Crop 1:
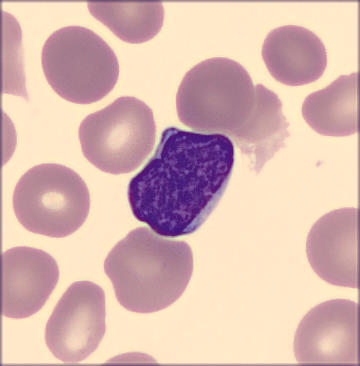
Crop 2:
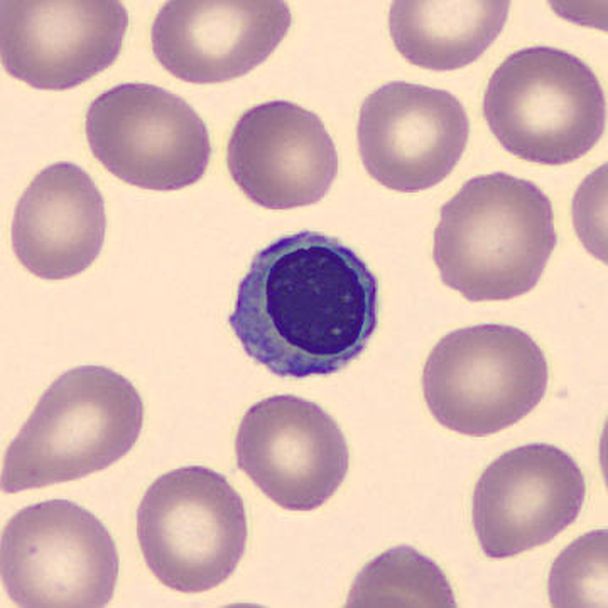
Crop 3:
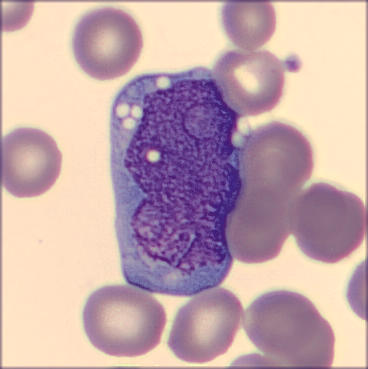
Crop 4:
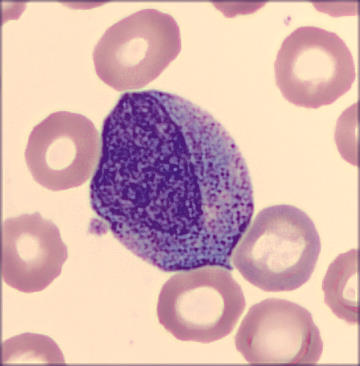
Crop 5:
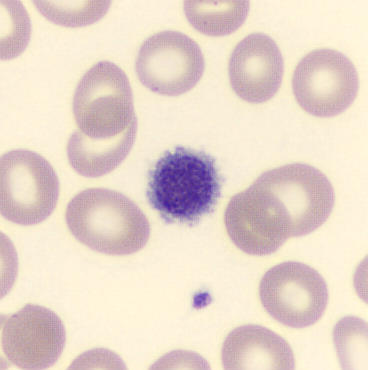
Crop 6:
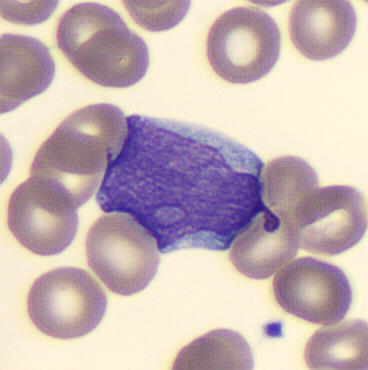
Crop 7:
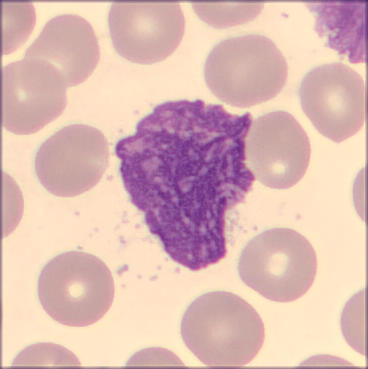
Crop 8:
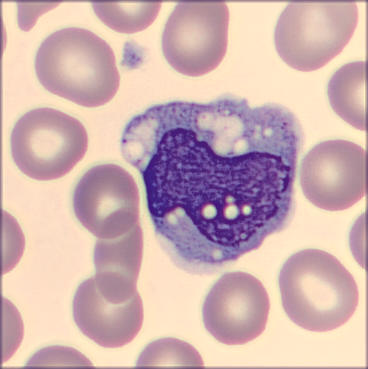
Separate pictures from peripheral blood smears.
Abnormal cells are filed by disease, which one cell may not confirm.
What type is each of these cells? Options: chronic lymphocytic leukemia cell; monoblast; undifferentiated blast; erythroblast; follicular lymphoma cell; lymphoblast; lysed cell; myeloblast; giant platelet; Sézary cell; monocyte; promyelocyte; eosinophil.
Crop 1: follicular lymphoma cell
Crop 2: erythroblast
Crop 3: lymphoblast
Crop 4: promyelocyte
Crop 5: giant platelet
Crop 6: myeloblast
Crop 7: lysed cell
Crop 8: monocyte